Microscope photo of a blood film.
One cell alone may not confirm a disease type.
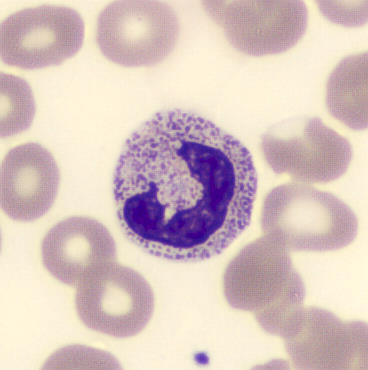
Classified as a neutrophil.